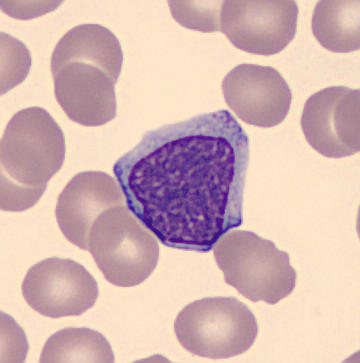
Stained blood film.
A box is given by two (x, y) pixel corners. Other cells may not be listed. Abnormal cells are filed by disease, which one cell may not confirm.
Hyperbasophilic/activated lymphocyte: (113, 106)-(251, 254)